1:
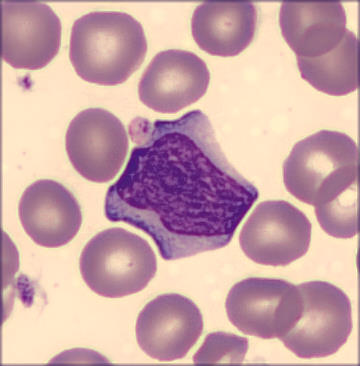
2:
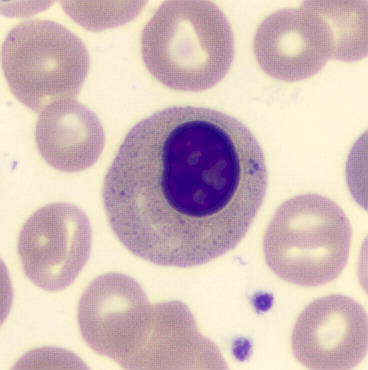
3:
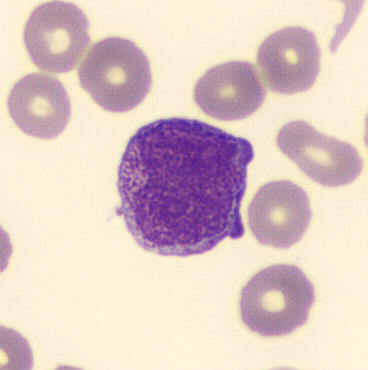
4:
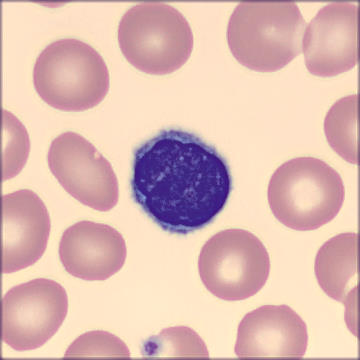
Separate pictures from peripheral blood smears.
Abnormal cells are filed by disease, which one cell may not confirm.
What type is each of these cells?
1: hyperbasophilic/activated lymphocyte
2: erythroblast
3: acute promyelocytic leukemia (AML-M3) cell
4: chronic lymphocytic leukemia cell